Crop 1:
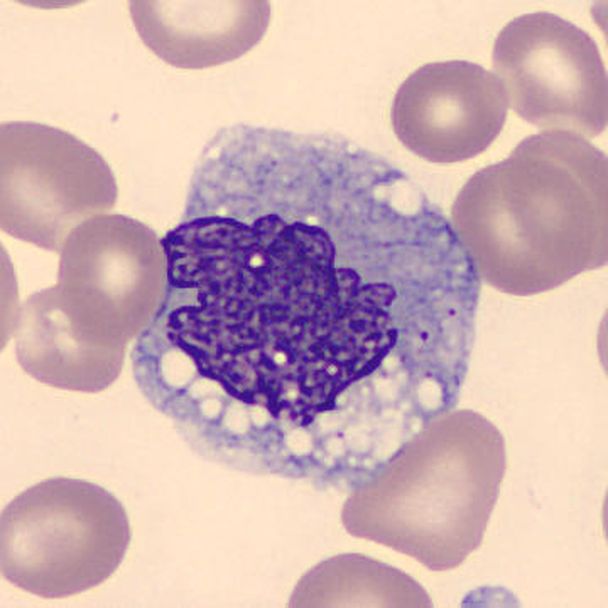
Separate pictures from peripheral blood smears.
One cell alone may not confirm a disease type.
Monocyte.
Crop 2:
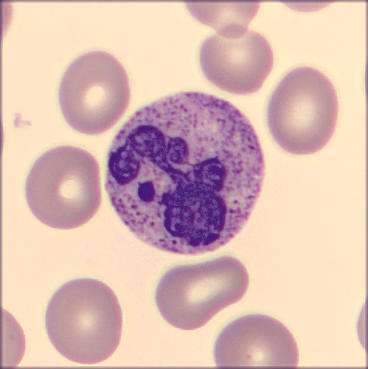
Neutrophil.
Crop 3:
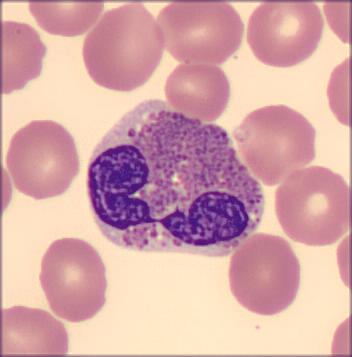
Eosinophil.